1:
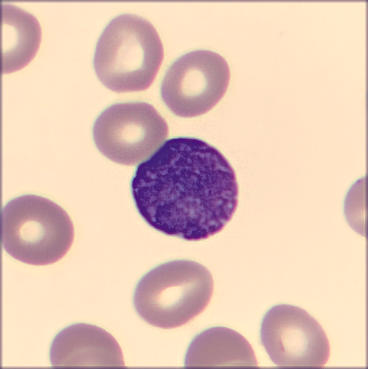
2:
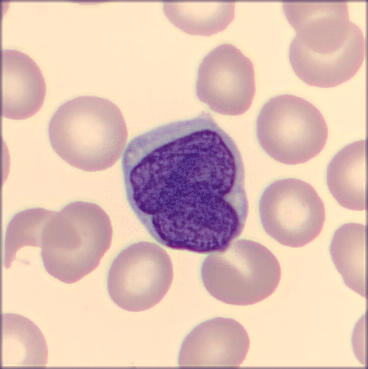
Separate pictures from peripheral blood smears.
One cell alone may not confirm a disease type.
1: lymphoblast
2: Sézary cell